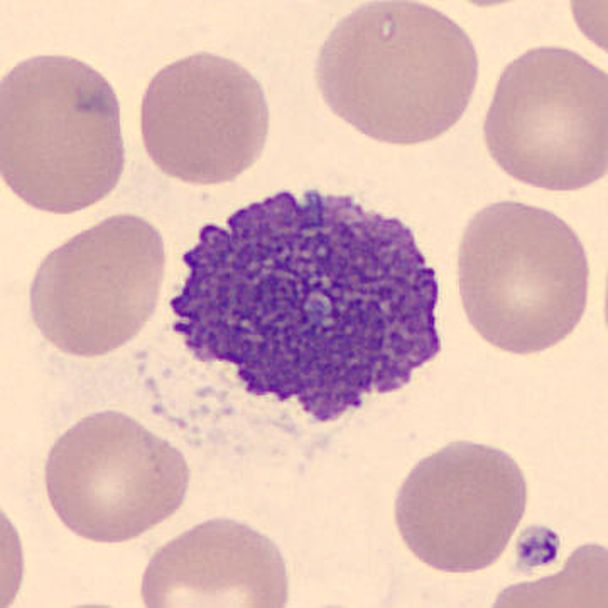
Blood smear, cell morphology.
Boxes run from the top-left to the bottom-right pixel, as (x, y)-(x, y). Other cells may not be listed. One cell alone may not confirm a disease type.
Lysed cell: (171, 185)-(443, 420)